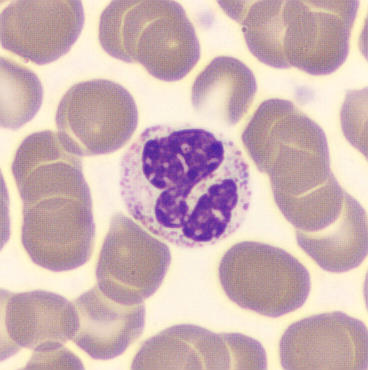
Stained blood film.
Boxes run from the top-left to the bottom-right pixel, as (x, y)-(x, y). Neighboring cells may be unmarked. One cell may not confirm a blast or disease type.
Neutrophil: (118, 120)-(254, 252)